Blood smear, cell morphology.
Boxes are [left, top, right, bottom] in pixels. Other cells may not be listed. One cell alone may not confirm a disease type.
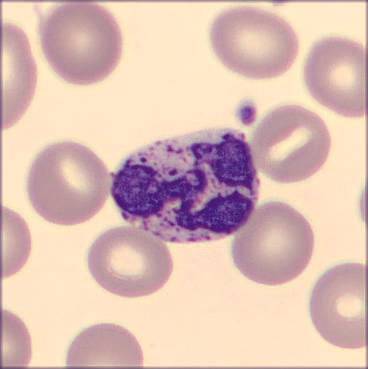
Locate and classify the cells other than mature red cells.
Basophil: [109, 124, 261, 244]